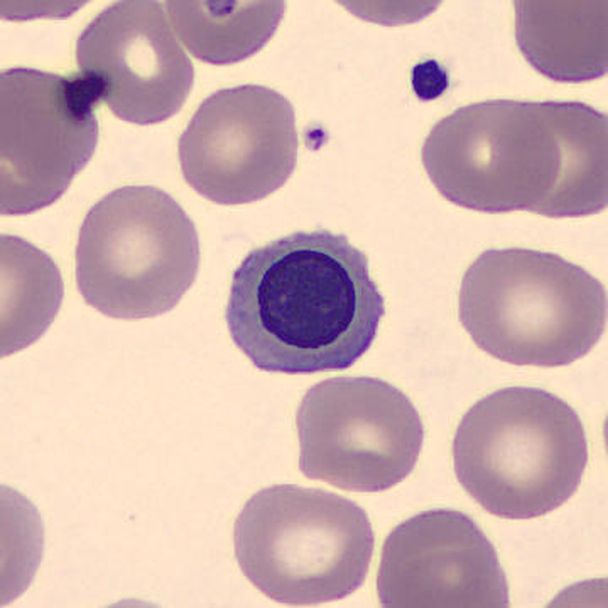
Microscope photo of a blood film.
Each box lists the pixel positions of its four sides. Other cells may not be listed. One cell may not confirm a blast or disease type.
Erythroblast: left=224, top=224, right=388, bottom=376